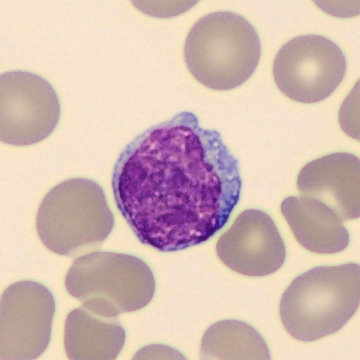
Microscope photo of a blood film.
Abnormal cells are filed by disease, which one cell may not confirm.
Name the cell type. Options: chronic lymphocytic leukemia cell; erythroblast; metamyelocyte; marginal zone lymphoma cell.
Chronic lymphocytic leukemia cell.